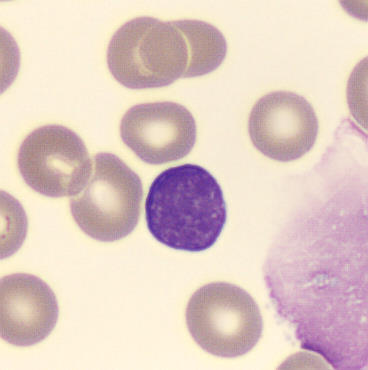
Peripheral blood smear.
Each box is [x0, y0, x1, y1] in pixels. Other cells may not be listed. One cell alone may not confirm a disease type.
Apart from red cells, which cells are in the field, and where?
Follicular lymphoma cell: [142, 160, 230, 255]